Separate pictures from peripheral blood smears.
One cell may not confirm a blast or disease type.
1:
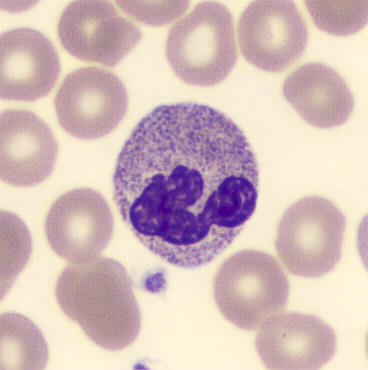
Neutrophil.
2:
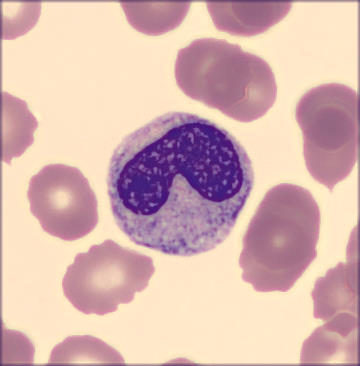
Metamyelocyte.
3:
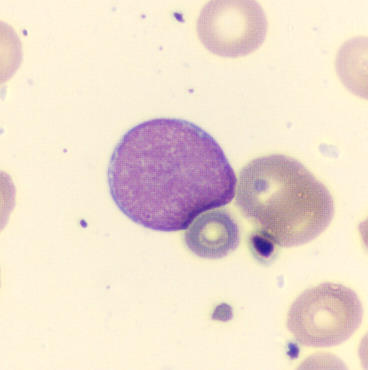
Lymphoblast.